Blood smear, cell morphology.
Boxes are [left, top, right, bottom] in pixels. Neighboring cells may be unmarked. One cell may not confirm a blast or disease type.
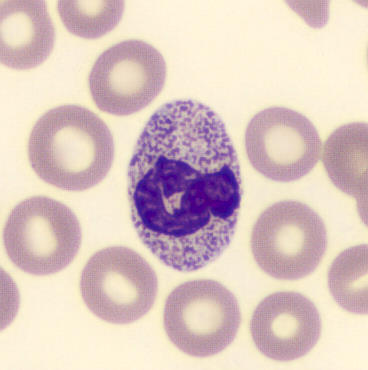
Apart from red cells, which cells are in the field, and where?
Neutrophil: [125, 100, 246, 273]